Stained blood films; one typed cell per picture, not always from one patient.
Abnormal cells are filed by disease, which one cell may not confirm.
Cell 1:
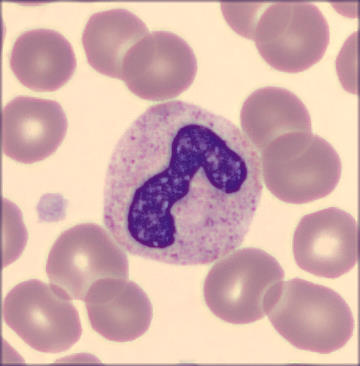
Neutrophil.
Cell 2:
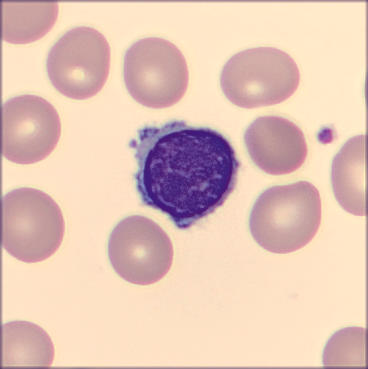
Lymphocyte.
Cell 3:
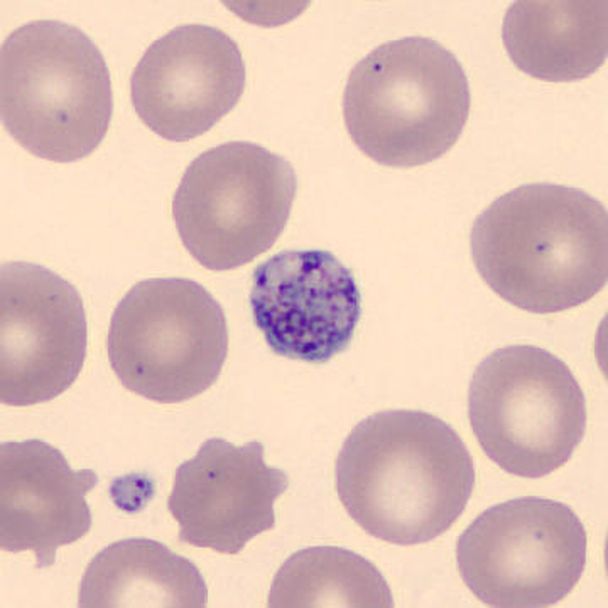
Giant platelet.